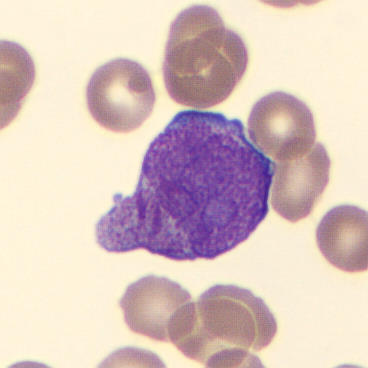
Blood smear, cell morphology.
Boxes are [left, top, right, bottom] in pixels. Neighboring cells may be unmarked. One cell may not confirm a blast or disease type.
Acute promyelocytic leukemia (AML-M3) cell: [93, 102, 273, 263]